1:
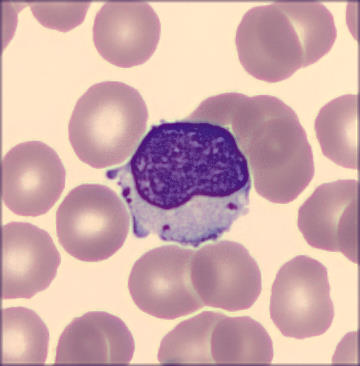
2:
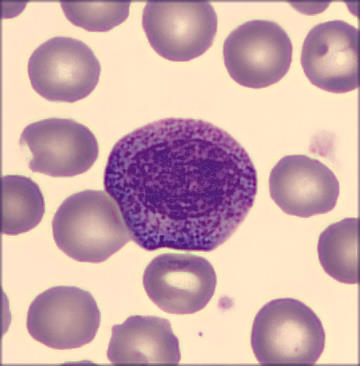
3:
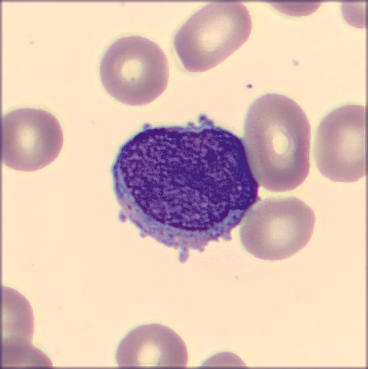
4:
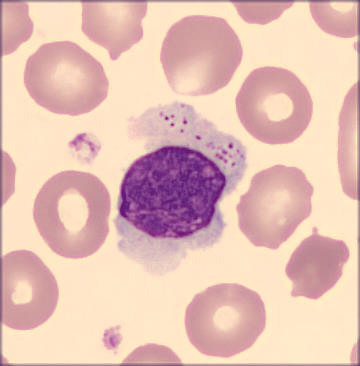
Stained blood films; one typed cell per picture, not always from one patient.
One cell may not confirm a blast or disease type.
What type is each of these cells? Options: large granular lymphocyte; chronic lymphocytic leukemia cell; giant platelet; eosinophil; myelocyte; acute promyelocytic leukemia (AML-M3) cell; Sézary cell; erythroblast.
1: large granular lymphocyte
2: myelocyte
3: acute promyelocytic leukemia (AML-M3) cell
4: large granular lymphocyte